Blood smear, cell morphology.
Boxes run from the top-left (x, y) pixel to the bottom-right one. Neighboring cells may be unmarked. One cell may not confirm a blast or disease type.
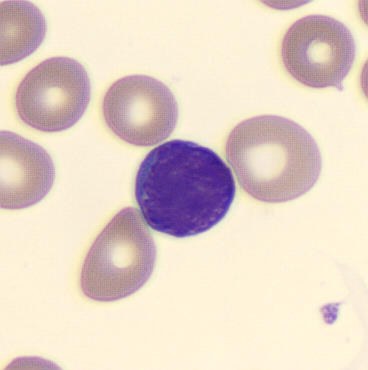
Lymphoblast: (132, 137) to (237, 239)